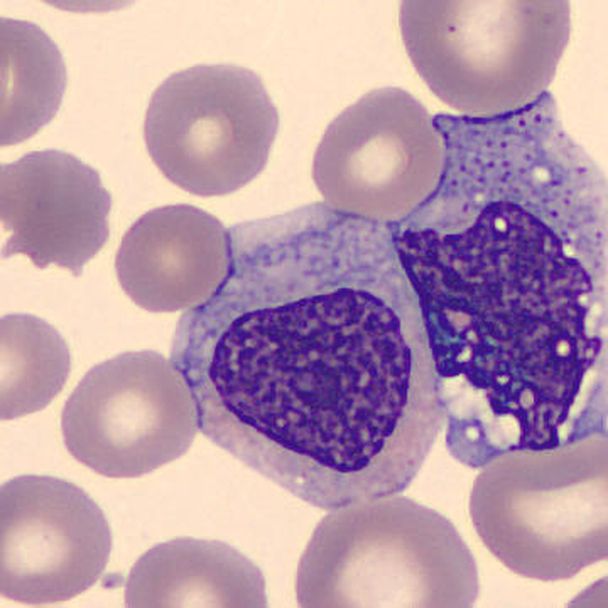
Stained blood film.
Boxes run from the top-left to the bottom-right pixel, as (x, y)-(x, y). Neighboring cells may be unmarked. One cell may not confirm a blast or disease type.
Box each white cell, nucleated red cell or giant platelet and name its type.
Myelocyte: (132, 229)-(464, 501)
Monocyte: (372, 80)-(608, 528)